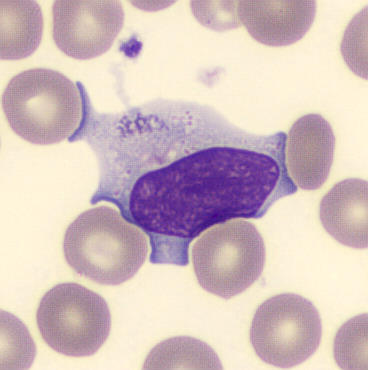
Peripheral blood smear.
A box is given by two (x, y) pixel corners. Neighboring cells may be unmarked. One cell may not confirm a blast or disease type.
Hyperbasophilic/activated lymphocyte: (89, 98)-(291, 265)